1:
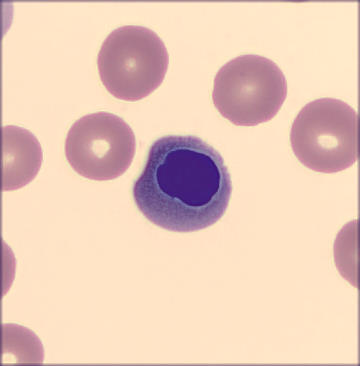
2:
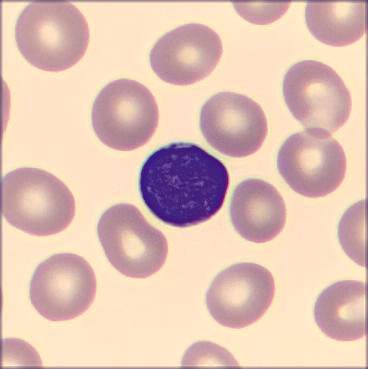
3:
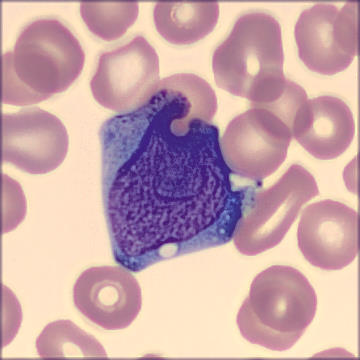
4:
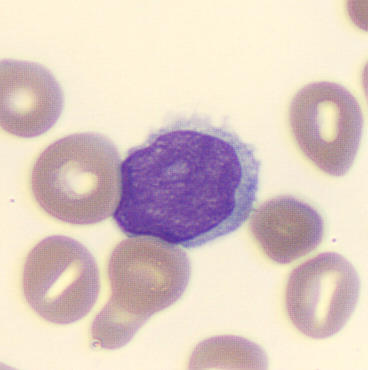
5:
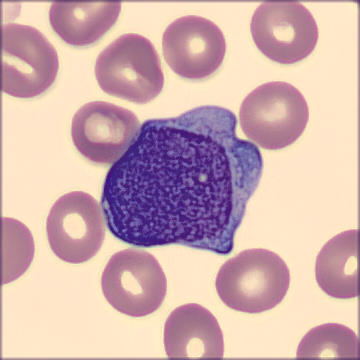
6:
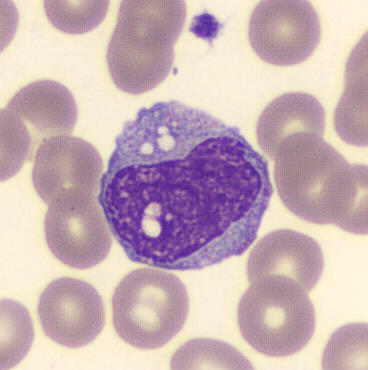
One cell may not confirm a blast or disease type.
Separate pictures from peripheral blood smears.
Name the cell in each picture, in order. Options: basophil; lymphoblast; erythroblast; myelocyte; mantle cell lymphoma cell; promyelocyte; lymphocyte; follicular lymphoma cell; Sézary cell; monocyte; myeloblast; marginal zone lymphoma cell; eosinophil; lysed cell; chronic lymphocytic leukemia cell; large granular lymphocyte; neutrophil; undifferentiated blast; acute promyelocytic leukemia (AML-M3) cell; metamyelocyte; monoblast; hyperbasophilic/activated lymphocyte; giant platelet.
1: erythroblast
2: chronic lymphocytic leukemia cell
3: lymphoblast
4: mantle cell lymphoma cell
5: acute promyelocytic leukemia (AML-M3) cell
6: monocyte